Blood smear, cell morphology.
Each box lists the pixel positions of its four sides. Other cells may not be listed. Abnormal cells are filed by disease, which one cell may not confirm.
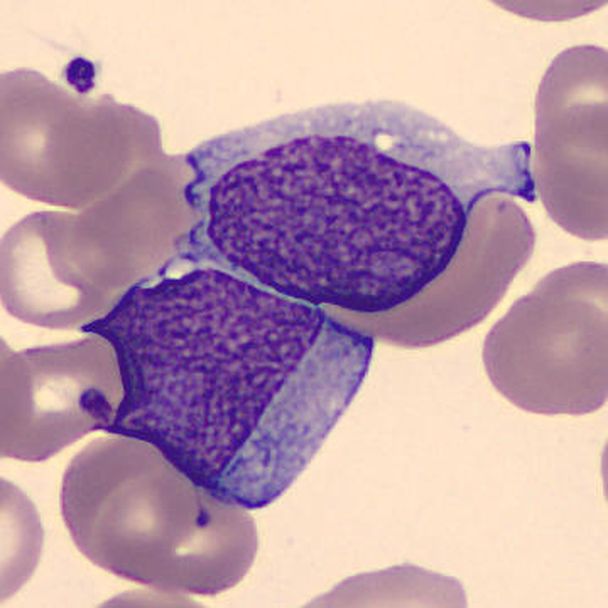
Myeloblast: left=82, top=242, right=378, bottom=510
Myeloblast: left=205, top=71, right=583, bottom=436